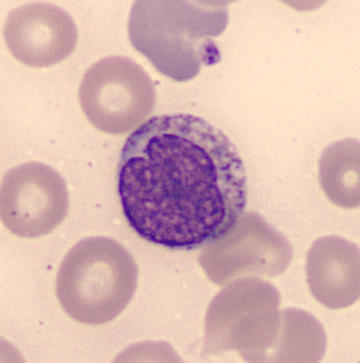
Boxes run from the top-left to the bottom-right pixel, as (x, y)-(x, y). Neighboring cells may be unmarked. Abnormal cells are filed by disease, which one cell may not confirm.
Microscope photo of a blood film.
Myelocyte: (113, 112)-(248, 253)